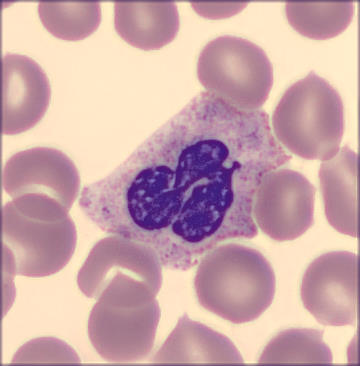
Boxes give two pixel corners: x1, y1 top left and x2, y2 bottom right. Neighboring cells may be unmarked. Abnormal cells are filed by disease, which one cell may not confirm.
Stained blood film.
x1=82 y1=93 x2=288 y2=273: neutrophil